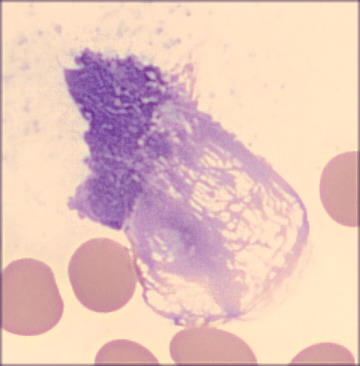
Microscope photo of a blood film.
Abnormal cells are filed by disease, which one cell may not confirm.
Classified as a lysed cell.